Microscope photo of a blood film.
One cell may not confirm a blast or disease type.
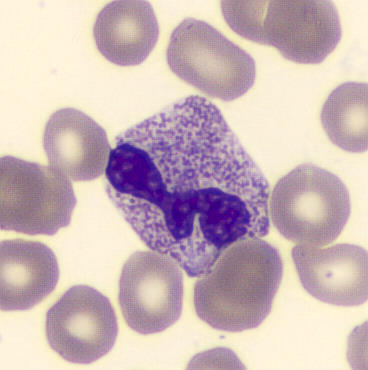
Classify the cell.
This is a neutrophil.